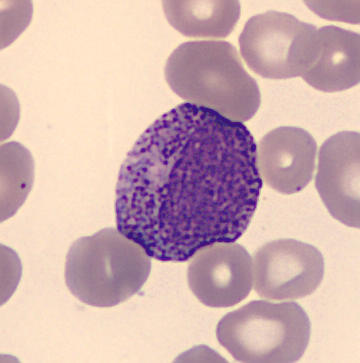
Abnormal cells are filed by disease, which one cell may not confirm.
Peripheral blood smear.
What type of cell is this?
The cell is a promyelocyte.